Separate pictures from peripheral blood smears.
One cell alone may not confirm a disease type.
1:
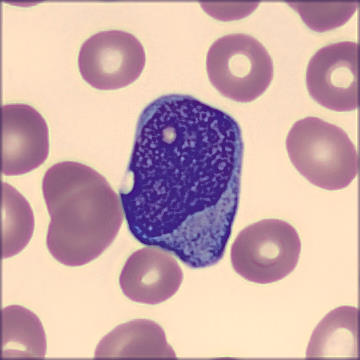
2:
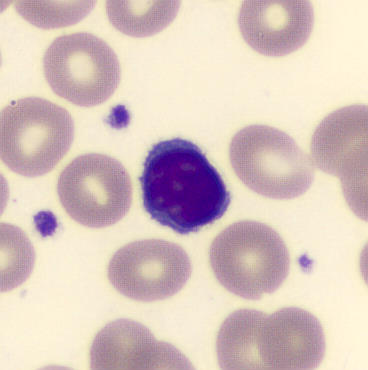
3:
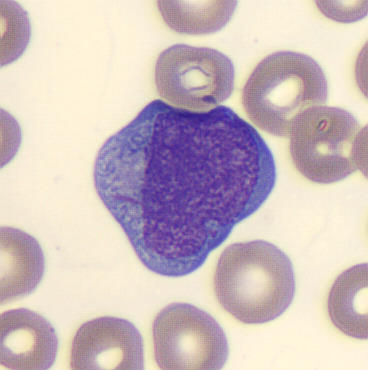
1: myeloblast
2: lymphocyte
3: myeloblast